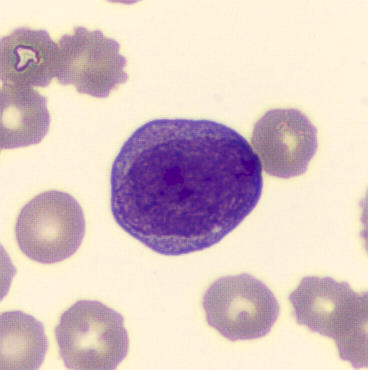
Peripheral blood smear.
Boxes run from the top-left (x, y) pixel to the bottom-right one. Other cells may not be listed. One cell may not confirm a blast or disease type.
Acute promyelocytic leukemia (AML-M3) cell: (106, 115) to (265, 259)